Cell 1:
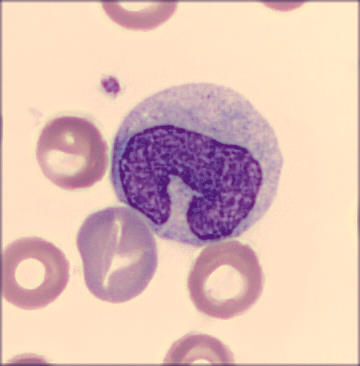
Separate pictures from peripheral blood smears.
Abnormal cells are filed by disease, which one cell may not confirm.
Monocyte.
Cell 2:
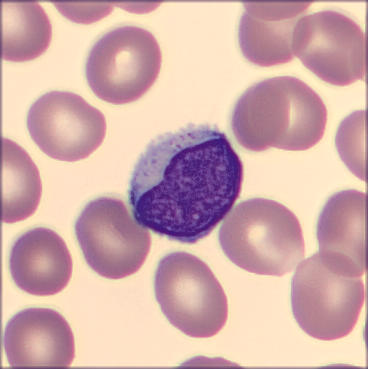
Large granular lymphocyte.
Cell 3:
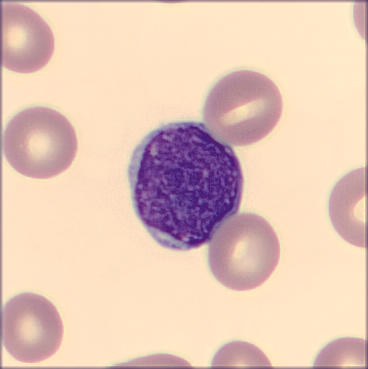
Lymphoblast.
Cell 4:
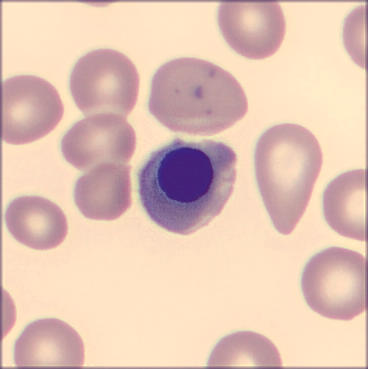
Erythroblast.